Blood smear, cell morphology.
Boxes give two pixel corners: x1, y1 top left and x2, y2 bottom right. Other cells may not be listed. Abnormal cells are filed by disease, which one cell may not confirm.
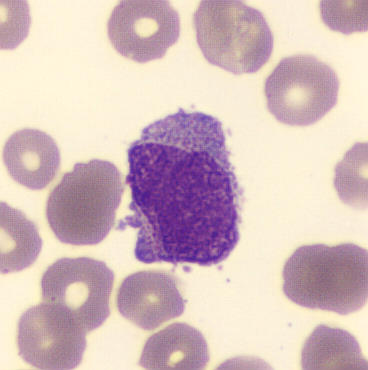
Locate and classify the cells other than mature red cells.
Acute promyelocytic leukemia (AML-M3) cell: x1=122 y1=108 x2=247 y2=268